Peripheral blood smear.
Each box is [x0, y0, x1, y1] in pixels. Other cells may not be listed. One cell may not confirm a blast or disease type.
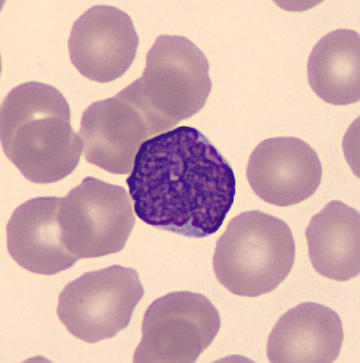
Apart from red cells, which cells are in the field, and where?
Follicular lymphoma cell: [126, 124, 236, 238]